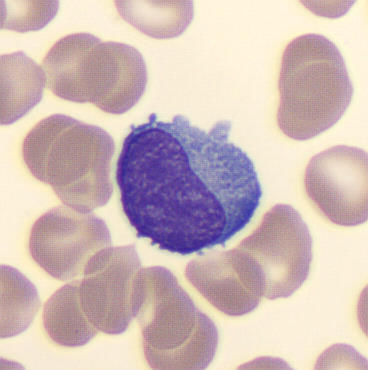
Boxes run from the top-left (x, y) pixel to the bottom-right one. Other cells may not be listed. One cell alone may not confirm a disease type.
Stained blood film.
(112, 111) to (266, 260): hyperbasophilic/activated lymphocyte